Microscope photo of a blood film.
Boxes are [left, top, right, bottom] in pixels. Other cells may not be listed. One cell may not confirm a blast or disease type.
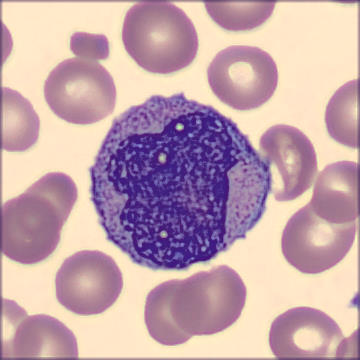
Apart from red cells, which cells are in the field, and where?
Acute promyelocytic leukemia (AML-M3) cell: [88, 90, 270, 272]